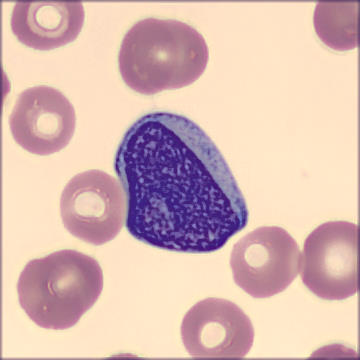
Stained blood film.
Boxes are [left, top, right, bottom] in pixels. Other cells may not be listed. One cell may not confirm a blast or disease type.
Undifferentiated blast: [112, 110, 249, 255]